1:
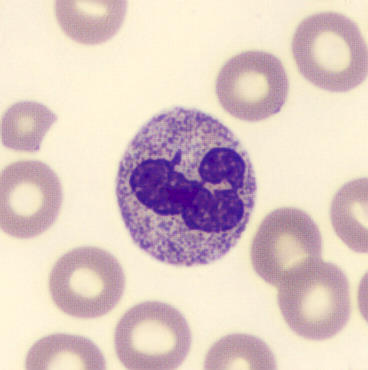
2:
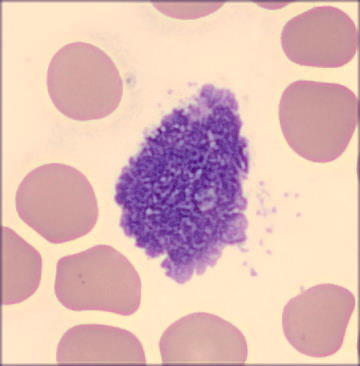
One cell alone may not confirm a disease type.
Stained blood films; one typed cell per picture, not always from one patient.
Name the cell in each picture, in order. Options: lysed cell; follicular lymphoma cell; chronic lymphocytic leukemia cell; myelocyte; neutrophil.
1: neutrophil
2: lysed cell